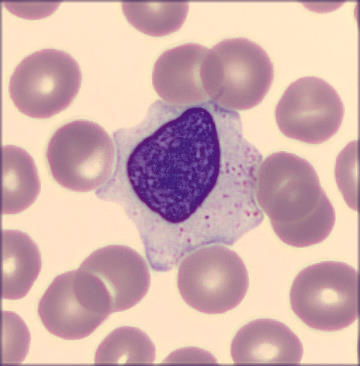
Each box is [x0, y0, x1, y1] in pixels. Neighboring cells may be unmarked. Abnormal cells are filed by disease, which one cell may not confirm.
Peripheral blood smear.
[113, 99, 263, 273]: large granular lymphocyte